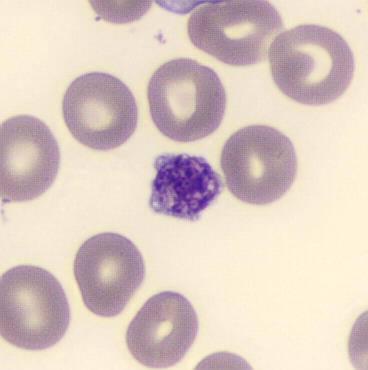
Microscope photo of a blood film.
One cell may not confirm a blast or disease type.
Giant platelet.